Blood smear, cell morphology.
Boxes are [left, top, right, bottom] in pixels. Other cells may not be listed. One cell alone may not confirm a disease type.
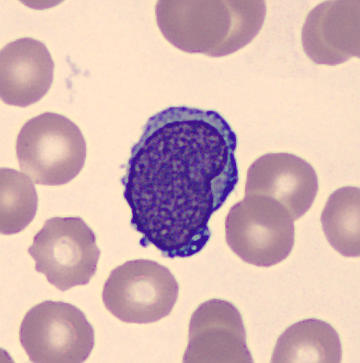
[121, 105, 240, 259]: lymphoblast